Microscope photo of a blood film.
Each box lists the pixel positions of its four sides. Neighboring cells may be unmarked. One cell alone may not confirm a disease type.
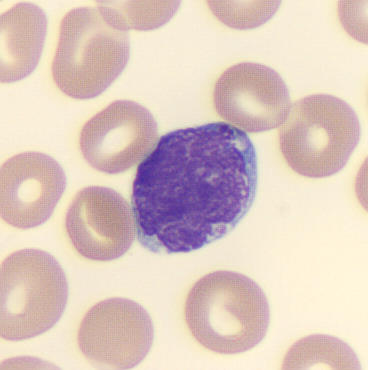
Lymphoblast: left=128, top=119, right=262, bottom=258